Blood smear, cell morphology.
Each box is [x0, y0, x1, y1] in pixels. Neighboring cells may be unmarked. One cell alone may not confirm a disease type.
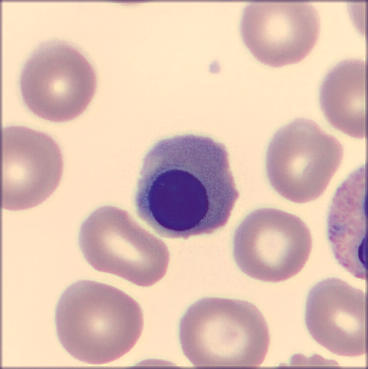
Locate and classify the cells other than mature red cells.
Erythroblast: [133, 133, 238, 239]